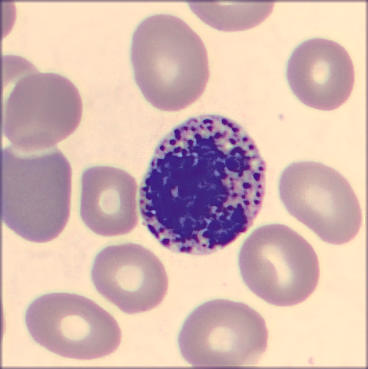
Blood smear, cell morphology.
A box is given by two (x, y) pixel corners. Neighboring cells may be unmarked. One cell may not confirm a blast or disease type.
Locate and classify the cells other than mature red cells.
Basophil: (137, 112)-(265, 257)